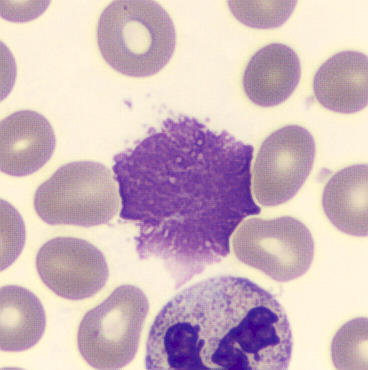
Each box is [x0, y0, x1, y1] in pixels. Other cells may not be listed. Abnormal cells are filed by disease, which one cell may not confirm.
Microscope photo of a blood film.
Lysed cell: [110, 111, 261, 270]